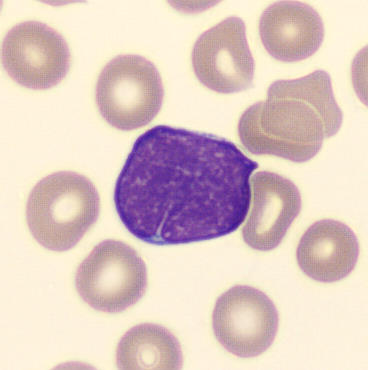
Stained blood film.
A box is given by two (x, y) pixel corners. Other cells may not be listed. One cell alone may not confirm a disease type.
(110, 123)-(257, 249): mantle cell lymphoma cell